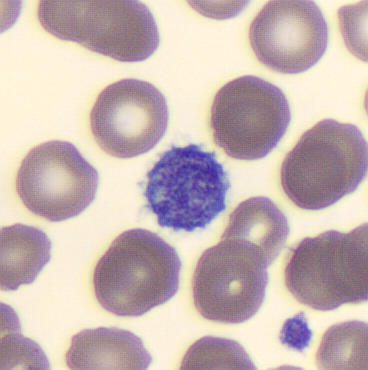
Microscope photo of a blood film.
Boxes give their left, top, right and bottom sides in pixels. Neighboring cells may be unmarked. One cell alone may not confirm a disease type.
Giant platelet: left=141, top=140, right=232, bottom=234